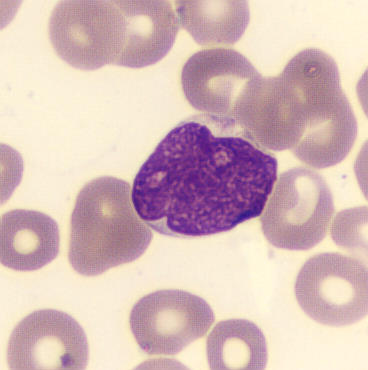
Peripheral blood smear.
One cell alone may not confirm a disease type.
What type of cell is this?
Myeloblast.